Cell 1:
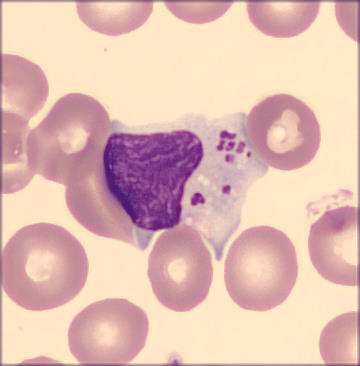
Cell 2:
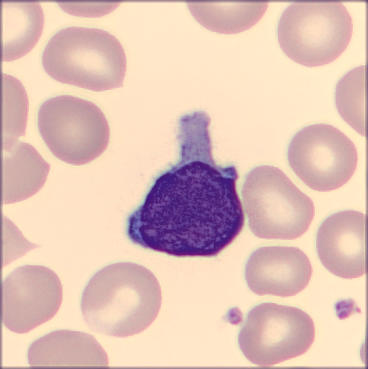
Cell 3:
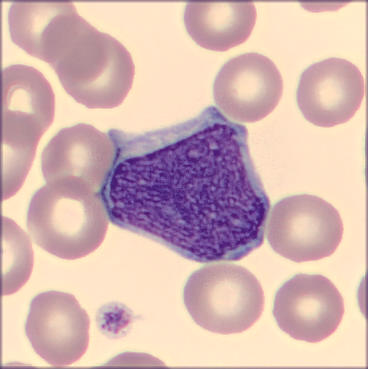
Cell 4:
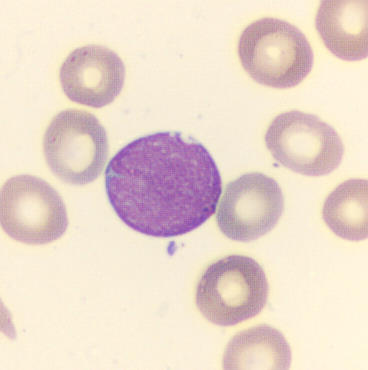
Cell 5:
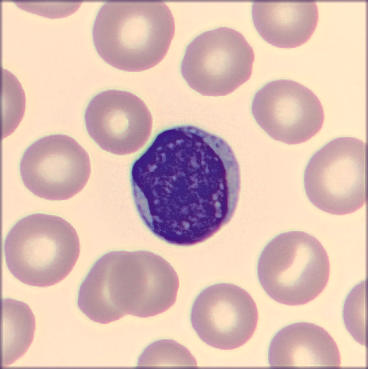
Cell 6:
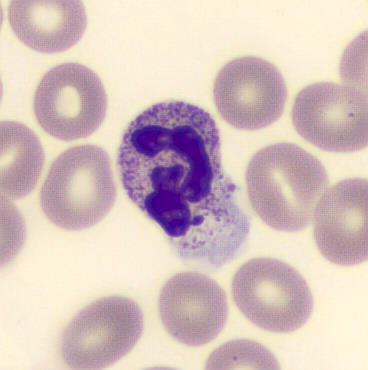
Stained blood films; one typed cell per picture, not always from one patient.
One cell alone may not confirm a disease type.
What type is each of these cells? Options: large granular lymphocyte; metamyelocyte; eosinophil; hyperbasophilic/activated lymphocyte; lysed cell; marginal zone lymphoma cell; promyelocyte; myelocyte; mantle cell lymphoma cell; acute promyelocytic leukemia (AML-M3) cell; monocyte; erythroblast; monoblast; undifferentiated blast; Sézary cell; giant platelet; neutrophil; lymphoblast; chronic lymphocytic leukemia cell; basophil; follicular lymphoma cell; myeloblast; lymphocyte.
Cell 1: large granular lymphocyte
Cell 2: lymphocyte
Cell 3: myeloblast
Cell 4: lymphoblast
Cell 5: chronic lymphocytic leukemia cell
Cell 6: neutrophil